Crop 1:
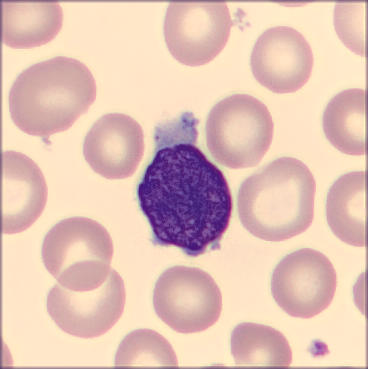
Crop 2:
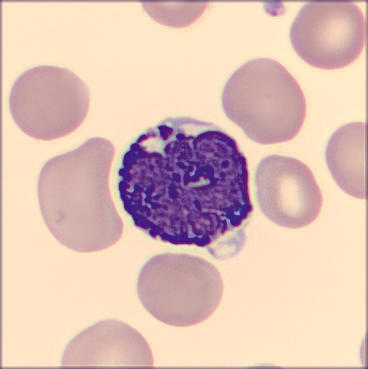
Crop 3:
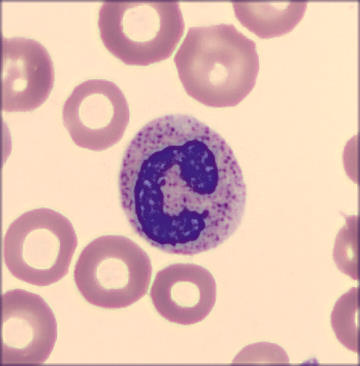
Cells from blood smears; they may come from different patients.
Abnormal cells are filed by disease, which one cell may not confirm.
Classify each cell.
Crop 1: Sézary cell
Crop 2: basophil
Crop 3: neutrophil